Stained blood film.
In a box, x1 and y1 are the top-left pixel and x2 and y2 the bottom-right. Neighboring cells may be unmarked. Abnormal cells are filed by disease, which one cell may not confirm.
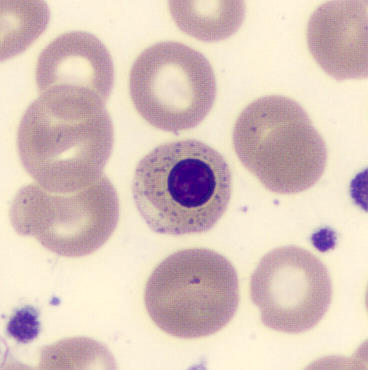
Erythroblast: x1=130 y1=137 x2=233 y2=238